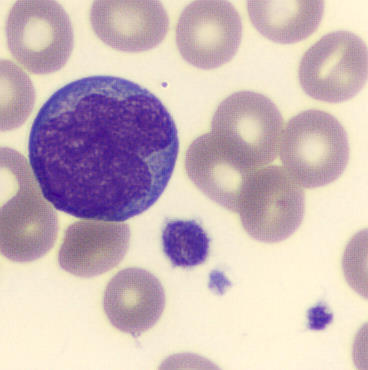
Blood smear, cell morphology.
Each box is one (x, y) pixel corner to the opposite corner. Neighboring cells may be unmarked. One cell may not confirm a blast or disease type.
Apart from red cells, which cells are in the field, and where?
Monoblast: (39, 74) to (195, 225)